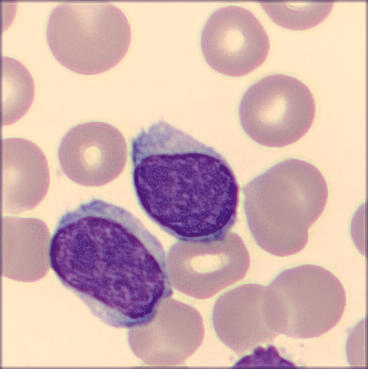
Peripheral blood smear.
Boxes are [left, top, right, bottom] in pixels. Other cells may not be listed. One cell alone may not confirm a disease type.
Chronic lymphocytic leukemia cell: [48, 198, 169, 330]
Chronic lymphocytic leukemia cell: [129, 120, 239, 241]